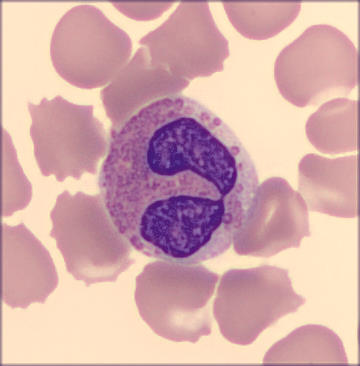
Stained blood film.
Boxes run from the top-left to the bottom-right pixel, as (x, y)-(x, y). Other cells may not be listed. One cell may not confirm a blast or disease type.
(98, 95)-(257, 264): eosinophil